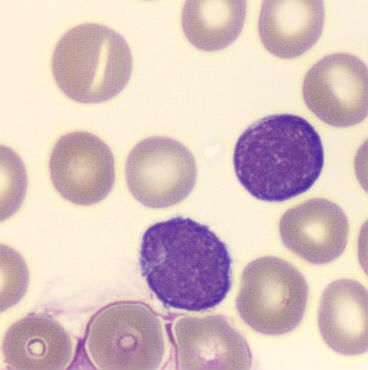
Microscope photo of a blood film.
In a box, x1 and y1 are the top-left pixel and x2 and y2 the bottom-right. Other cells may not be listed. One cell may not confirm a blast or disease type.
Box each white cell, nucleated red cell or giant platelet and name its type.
Follicular lymphoma cell: x1=136 y1=212 x2=235 y2=313
Follicular lymphoma cell: x1=231 y1=111 x2=325 y2=202